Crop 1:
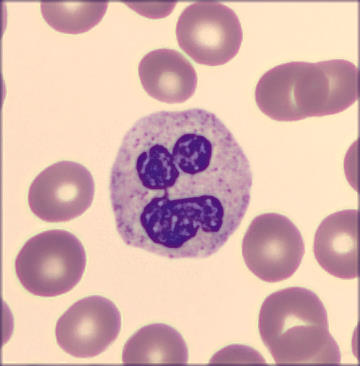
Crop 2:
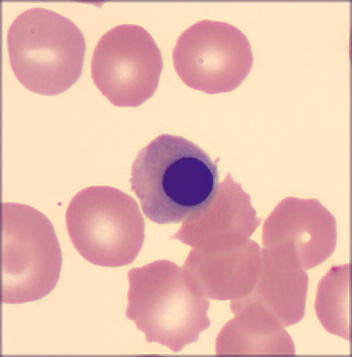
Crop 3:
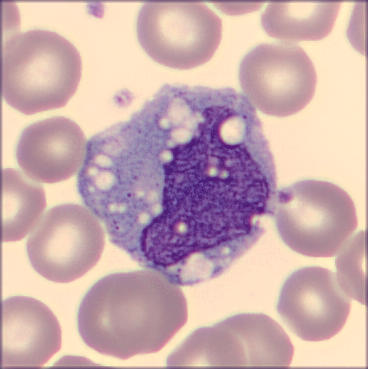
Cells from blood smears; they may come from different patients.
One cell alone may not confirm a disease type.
Crop 1: neutrophil
Crop 2: erythroblast
Crop 3: monocyte